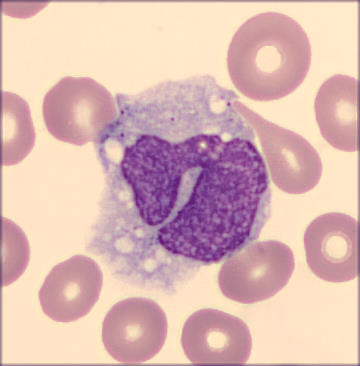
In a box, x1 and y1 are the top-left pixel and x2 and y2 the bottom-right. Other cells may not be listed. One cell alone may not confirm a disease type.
Microscope photo of a blood film.
Monocyte: x1=85 y1=73 x2=269 y2=297